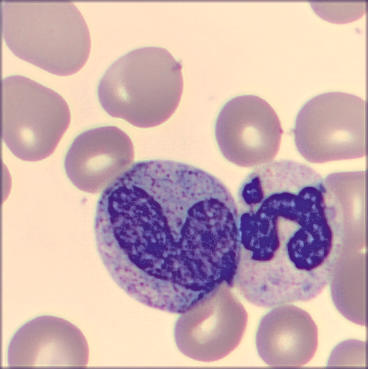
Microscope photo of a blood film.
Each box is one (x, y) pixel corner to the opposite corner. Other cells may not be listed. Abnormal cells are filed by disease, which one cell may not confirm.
Monocyte: (92, 158) to (240, 313)
Neutrophil: (219, 128) to (340, 312)